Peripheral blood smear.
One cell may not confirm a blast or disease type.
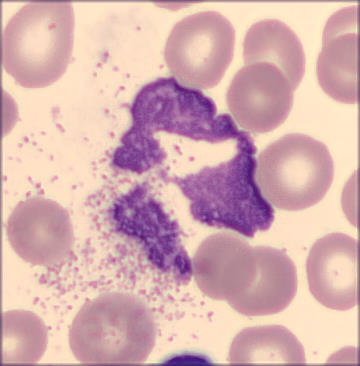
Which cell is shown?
The cell is a lysed cell.